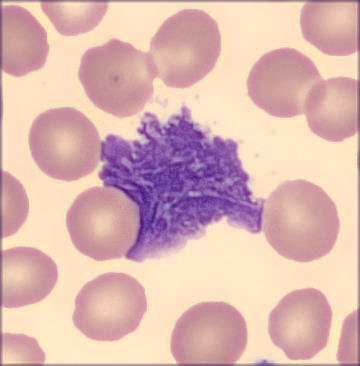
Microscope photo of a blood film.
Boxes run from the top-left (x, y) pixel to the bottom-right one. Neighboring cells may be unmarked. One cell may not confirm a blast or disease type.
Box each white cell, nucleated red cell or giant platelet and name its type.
Lysed cell: (95, 106) to (259, 261)